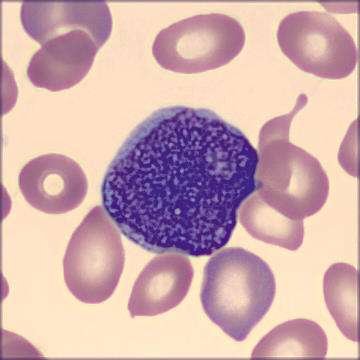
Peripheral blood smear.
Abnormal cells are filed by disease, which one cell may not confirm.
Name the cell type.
Undifferentiated blast.